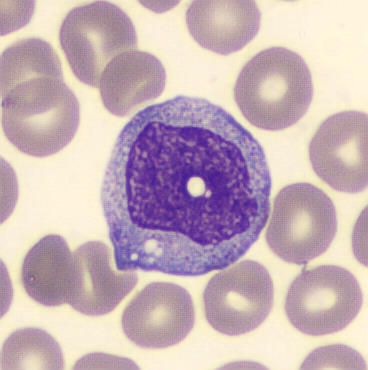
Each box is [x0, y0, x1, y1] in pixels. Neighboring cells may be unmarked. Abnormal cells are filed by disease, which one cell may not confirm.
Blood smear, cell morphology.
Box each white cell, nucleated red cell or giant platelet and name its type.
Monocyte: [97, 92, 276, 278]